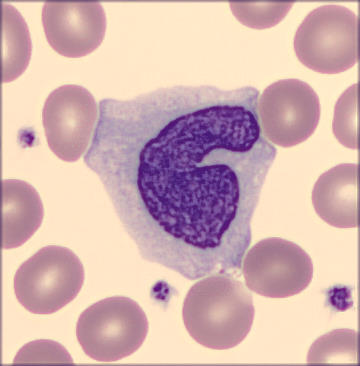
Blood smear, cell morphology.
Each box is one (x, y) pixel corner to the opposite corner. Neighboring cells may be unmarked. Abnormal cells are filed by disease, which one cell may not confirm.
Monocyte: (86, 79) to (276, 280)